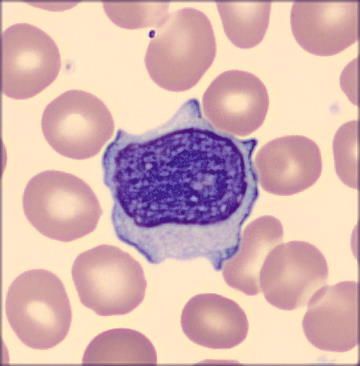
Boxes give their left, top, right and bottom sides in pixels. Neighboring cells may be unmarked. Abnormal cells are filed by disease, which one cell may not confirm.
Peripheral blood smear.
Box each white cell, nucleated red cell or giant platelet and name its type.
Chronic lymphocytic leukemia cell: left=100, top=102, right=256, bottom=266